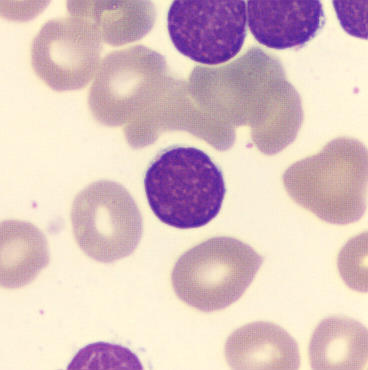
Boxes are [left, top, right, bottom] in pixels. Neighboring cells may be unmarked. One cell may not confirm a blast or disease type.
Blood smear, cell morphology.
Follicular lymphoma cell: [143, 144, 227, 231]